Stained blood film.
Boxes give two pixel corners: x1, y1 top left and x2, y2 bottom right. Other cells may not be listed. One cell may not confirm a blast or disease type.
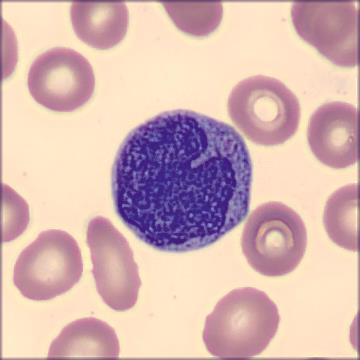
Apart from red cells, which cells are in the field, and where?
Acute promyelocytic leukemia (AML-M3) cell: x1=109 y1=107 x2=255 y2=254